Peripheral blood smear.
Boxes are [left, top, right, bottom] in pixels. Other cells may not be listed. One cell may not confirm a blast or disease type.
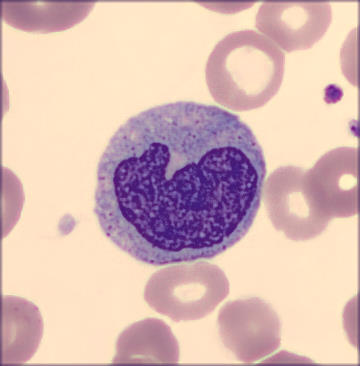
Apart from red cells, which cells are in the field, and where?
Monocyte: [92, 100, 263, 269]